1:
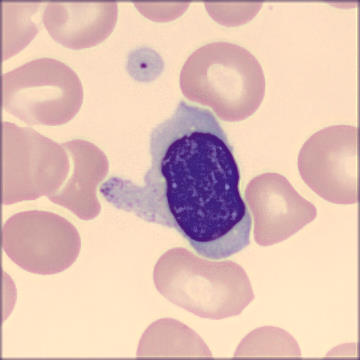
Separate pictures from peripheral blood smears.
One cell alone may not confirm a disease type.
Large granular lymphocyte.
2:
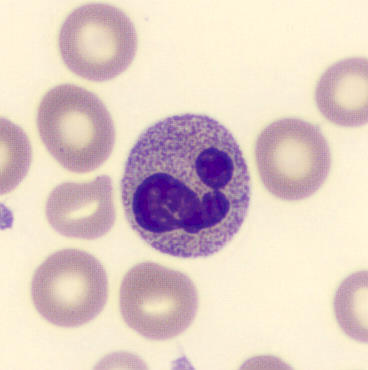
Neutrophil.
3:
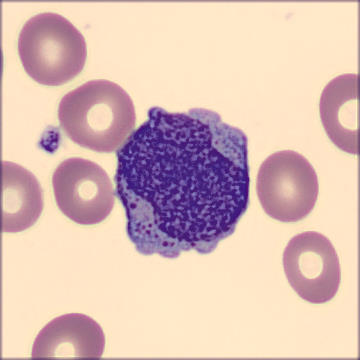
Acute promyelocytic leukemia (AML-M3) cell.
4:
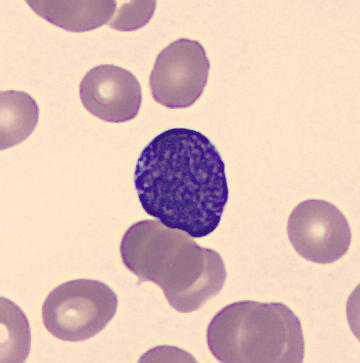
Lymphoblast.
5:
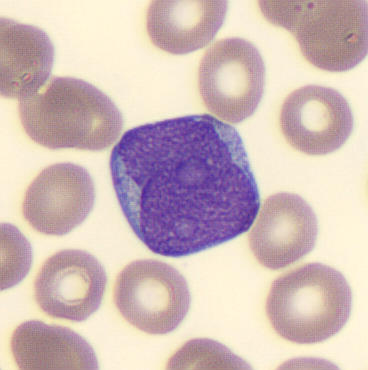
Undifferentiated blast.
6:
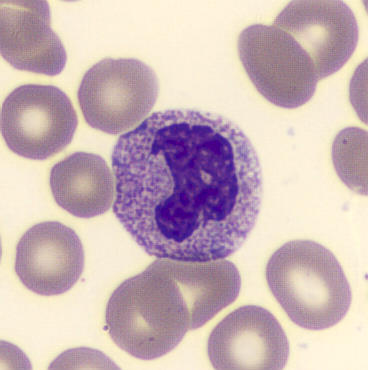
Neutrophil.